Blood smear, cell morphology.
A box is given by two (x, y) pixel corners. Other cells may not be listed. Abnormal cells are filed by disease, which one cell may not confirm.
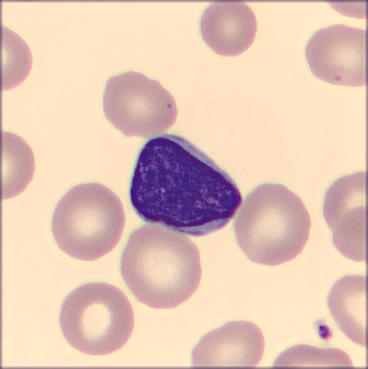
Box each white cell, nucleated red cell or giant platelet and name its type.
Chronic lymphocytic leukemia cell: (127, 132)-(241, 237)